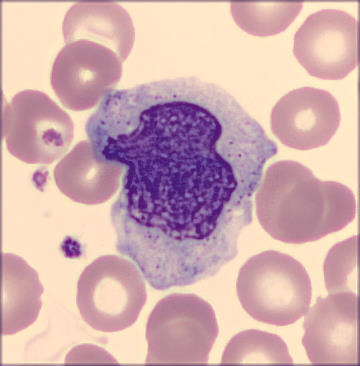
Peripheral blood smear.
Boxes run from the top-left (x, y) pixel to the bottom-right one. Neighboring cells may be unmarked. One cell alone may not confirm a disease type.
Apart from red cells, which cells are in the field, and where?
Monocyte: (86, 74) to (273, 289)